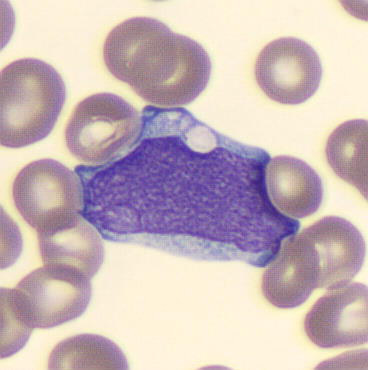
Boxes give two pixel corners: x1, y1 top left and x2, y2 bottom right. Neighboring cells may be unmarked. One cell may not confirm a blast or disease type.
Microscope photo of a blood film.
x1=75 y1=99 x2=298 y2=268: myeloblast